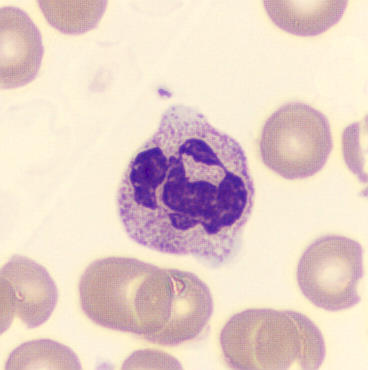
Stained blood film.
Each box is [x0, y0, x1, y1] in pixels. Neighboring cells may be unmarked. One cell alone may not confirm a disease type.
Neutrophil: [114, 104, 258, 269]